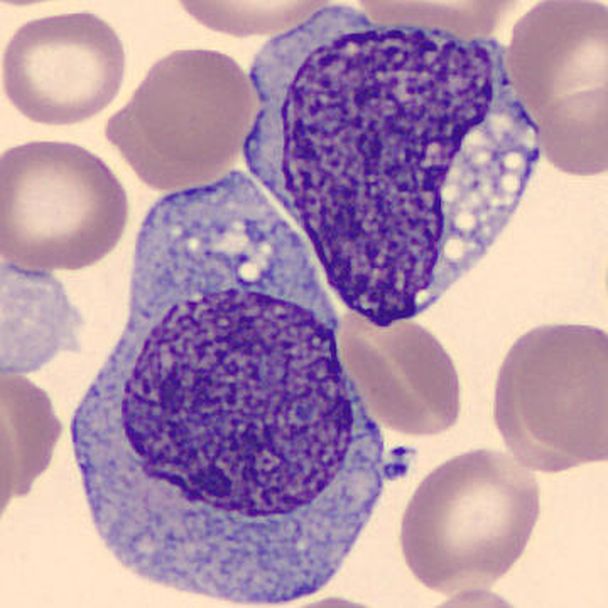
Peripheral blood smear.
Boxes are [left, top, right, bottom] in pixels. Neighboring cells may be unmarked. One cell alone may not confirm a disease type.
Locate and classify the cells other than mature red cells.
Monoblast: [74, 166, 389, 604]
Monoblast: [246, 0, 537, 327]